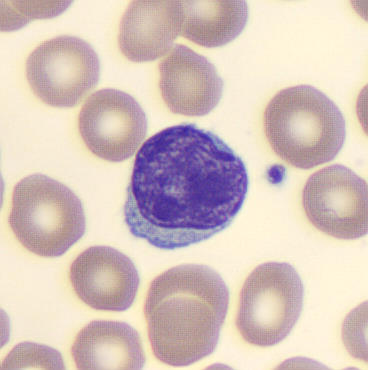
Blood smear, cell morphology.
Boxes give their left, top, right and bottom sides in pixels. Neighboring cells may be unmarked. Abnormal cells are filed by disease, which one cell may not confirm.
Chronic lymphocytic leukemia cell: left=123, top=120, right=252, bottom=251